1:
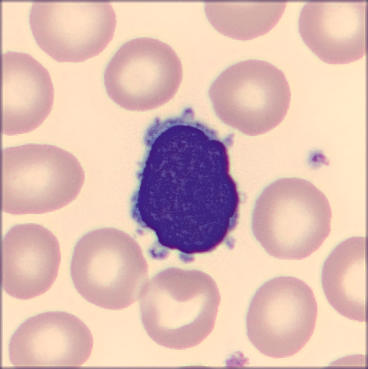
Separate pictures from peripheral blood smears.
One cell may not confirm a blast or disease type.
Sézary cell.
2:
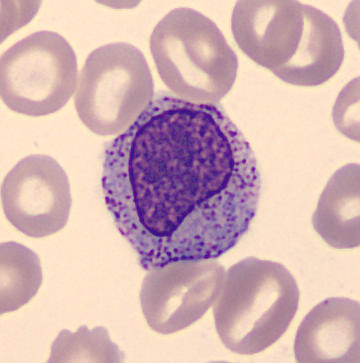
Myelocyte.
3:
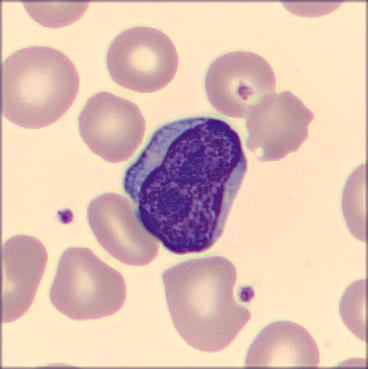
Chronic lymphocytic leukemia cell.